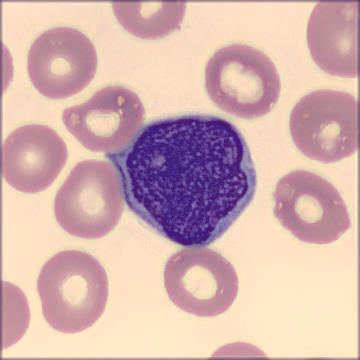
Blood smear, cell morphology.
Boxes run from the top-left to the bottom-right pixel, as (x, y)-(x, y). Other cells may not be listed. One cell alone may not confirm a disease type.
Undifferentiated blast: (117, 112)-(258, 247)